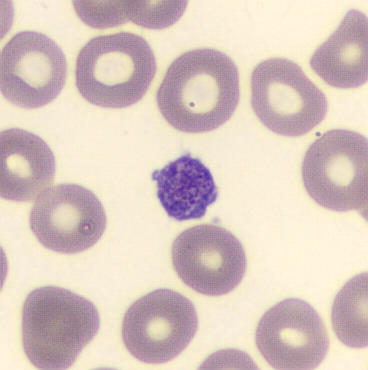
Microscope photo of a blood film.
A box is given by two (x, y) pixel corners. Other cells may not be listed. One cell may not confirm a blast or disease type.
Giant platelet: (150, 155)-(220, 221)